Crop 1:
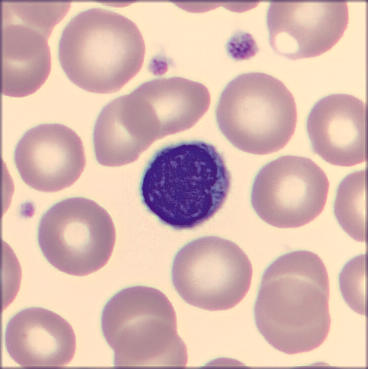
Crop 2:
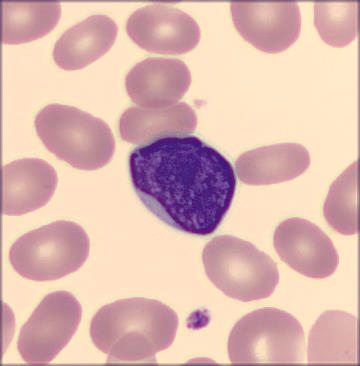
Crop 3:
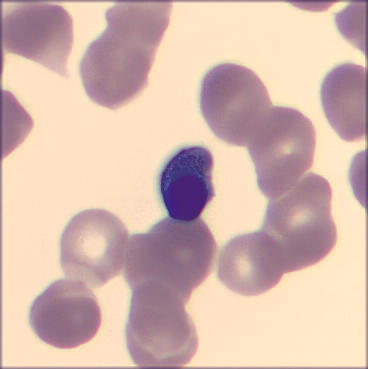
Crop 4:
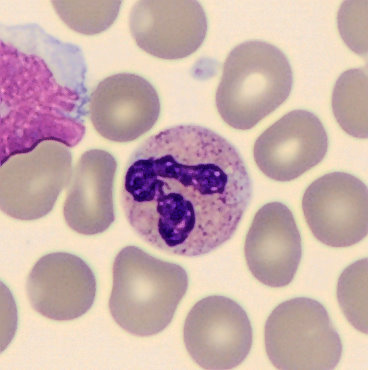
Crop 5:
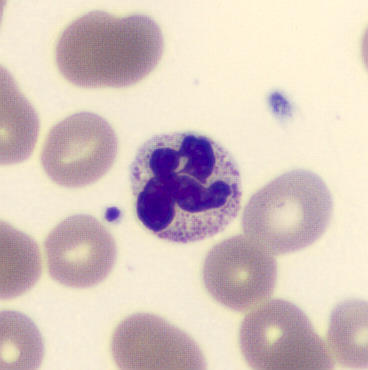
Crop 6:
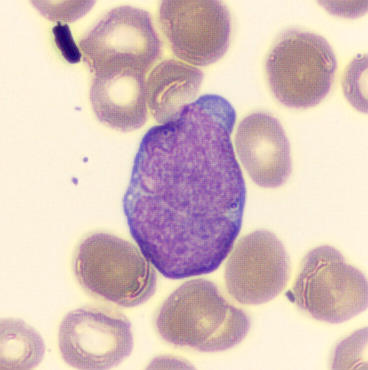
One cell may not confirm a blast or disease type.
Cells from blood smears; they may come from different patients.
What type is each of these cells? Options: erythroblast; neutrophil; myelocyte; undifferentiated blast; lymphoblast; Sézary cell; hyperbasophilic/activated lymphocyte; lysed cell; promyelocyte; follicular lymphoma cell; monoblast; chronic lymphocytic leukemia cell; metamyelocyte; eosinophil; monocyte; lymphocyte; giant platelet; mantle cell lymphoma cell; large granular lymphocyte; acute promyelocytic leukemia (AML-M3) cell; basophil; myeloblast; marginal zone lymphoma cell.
Crop 1: lymphocyte
Crop 2: lymphoblast
Crop 3: erythroblast
Crop 4: neutrophil
Crop 5: neutrophil
Crop 6: acute promyelocytic leukemia (AML-M3) cell